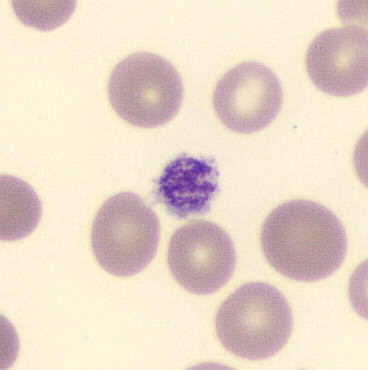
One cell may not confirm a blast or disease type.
Blood smear, cell morphology.
Giant platelet.